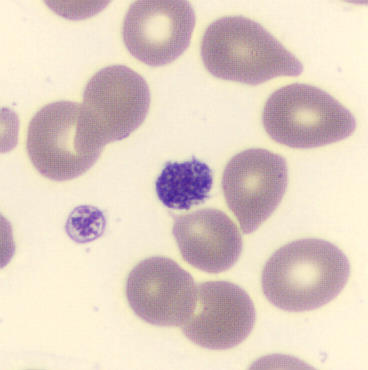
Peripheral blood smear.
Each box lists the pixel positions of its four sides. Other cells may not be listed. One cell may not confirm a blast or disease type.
Giant platelet: left=152, top=157, right=214, bottom=215